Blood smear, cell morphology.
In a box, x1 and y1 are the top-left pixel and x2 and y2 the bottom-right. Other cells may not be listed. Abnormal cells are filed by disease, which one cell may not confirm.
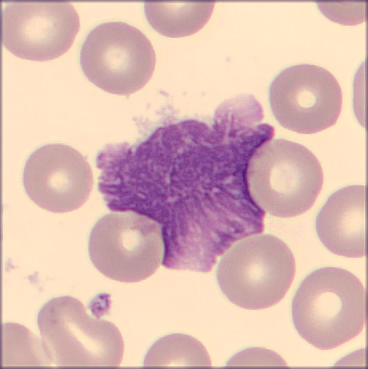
Lysed cell: x1=95 y1=107 x2=269 y2=274